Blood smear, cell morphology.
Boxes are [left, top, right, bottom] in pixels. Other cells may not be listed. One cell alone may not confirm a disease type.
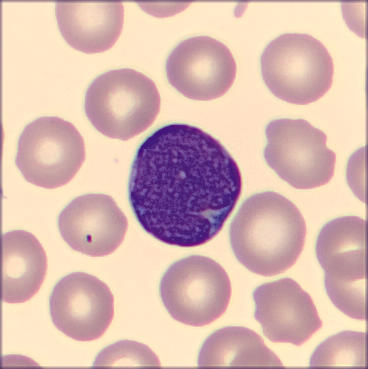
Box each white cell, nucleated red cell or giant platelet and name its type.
Lymphoblast: [126, 121, 243, 249]